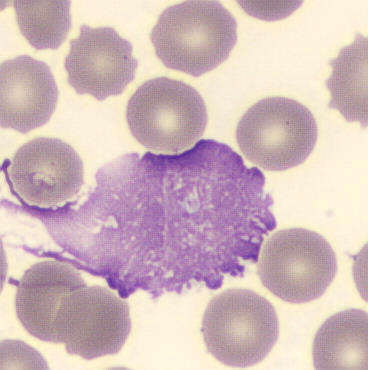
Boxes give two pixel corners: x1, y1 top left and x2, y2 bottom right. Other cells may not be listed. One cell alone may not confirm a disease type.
Blood smear, cell morphology.
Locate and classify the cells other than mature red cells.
Lysed cell: x1=57 y1=137 x2=277 y2=298